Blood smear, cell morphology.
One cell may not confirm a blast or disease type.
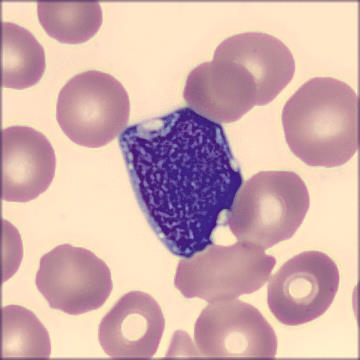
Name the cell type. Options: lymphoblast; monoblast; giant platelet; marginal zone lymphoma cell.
The cell is a lymphoblast.